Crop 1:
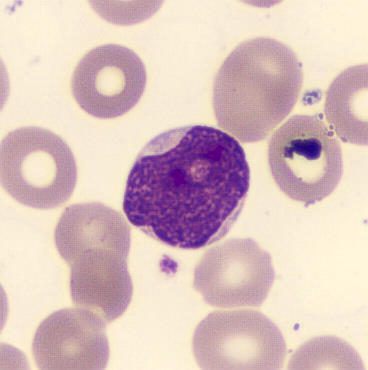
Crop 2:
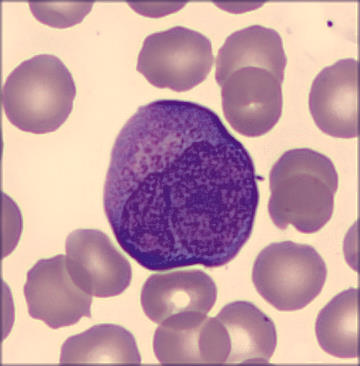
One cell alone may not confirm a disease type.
Separate pictures from peripheral blood smears.
Crop 1: myeloblast
Crop 2: acute promyelocytic leukemia (AML-M3) cell